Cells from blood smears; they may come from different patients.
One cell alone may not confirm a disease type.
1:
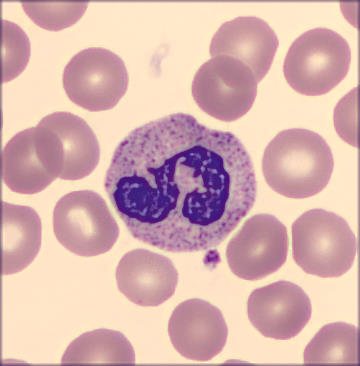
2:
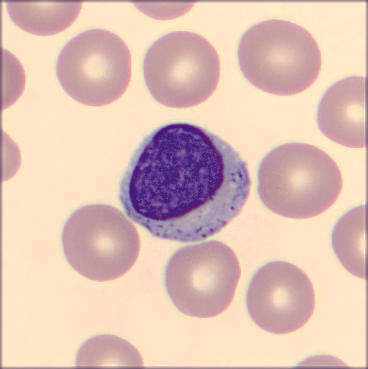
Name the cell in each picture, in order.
1: neutrophil
2: large granular lymphocyte